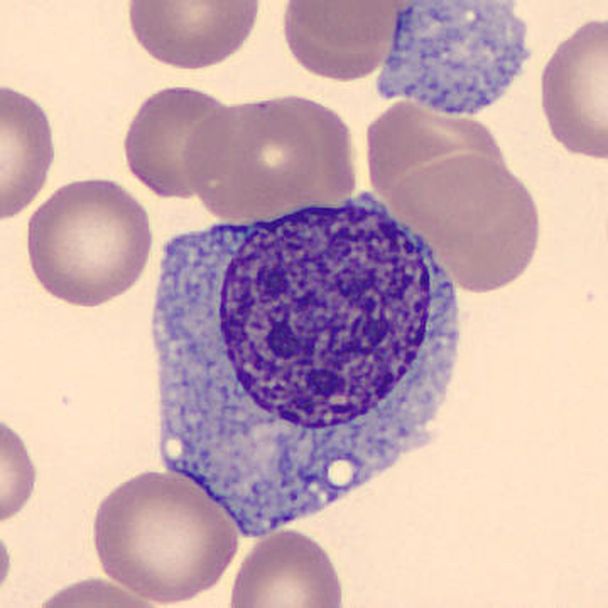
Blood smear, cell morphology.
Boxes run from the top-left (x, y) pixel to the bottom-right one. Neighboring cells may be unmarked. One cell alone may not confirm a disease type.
Monoblast: (148, 186) to (464, 535)